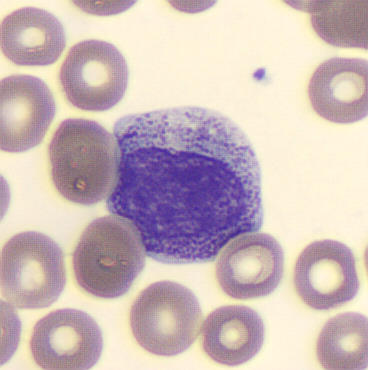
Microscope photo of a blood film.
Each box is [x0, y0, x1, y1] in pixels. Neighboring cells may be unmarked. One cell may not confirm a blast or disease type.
Myelocyte: [103, 101, 269, 267]